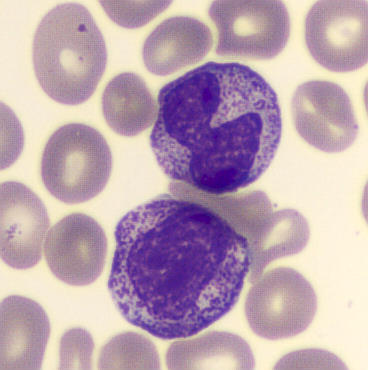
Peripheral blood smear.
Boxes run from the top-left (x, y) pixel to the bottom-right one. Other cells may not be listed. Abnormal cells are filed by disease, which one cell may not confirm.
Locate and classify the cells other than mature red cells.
Myelocyte: (103, 191) to (251, 341)
Neutrophil: (126, 34) to (295, 191)